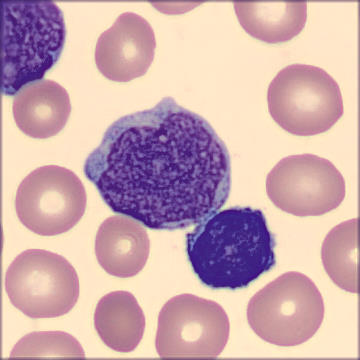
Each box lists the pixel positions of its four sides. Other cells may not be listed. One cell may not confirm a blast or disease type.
Peripheral blood smear.
Undifferentiated blast: left=0, top=0, right=67, bottom=98
Undifferentiated blast: left=82, top=98, right=233, bottom=234